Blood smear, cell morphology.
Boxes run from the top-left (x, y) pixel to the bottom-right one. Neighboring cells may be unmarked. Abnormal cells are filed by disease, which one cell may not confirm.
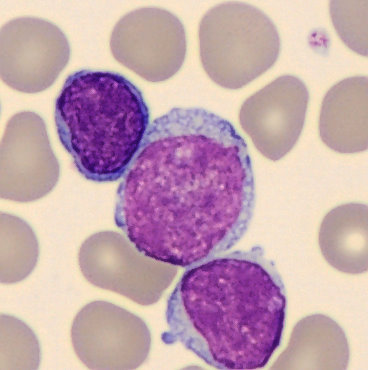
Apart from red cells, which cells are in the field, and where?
Chronic lymphocytic leukemia cell: (52, 66) to (151, 183)
Chronic lymphocytic leukemia cell: (114, 106) to (258, 268)
Chronic lymphocytic leukemia cell: (165, 244) to (287, 370)
3 cells are marked: chronic lymphocytic leukemia cell (3).